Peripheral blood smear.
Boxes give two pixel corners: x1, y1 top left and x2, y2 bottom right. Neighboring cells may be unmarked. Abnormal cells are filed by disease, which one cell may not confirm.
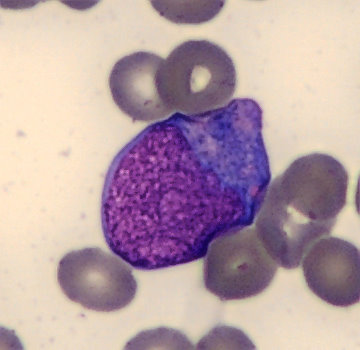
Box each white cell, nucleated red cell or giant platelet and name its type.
Myeloblast: x1=98 y1=98 x2=270 y2=272